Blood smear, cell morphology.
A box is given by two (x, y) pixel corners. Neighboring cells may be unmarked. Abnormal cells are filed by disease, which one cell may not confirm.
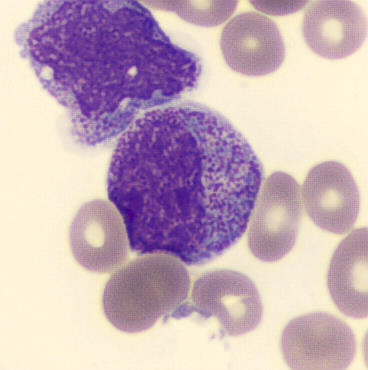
(31, 0)-(186, 131): monocyte
(105, 99)-(265, 266): promyelocyte